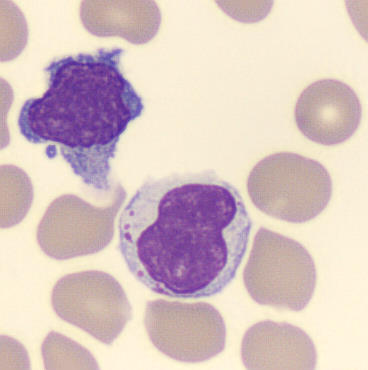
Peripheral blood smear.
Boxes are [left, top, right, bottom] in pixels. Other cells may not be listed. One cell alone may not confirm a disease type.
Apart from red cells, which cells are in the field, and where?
Lymphocyte: [0, 33, 126, 159]
Large granular lymphocyte: [117, 170, 254, 302]